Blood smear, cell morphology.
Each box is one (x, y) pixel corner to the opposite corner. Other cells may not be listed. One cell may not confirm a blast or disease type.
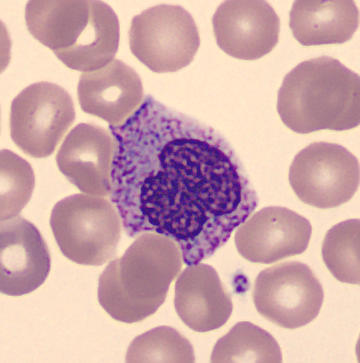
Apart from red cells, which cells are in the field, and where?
Metamyelocyte: (107, 98) to (256, 265)